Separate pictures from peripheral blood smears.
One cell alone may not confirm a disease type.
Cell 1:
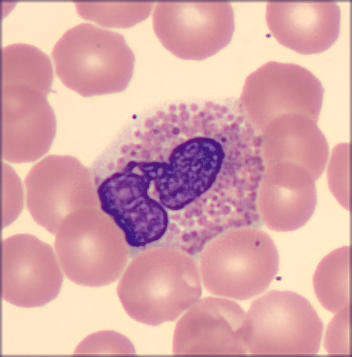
Eosinophil.
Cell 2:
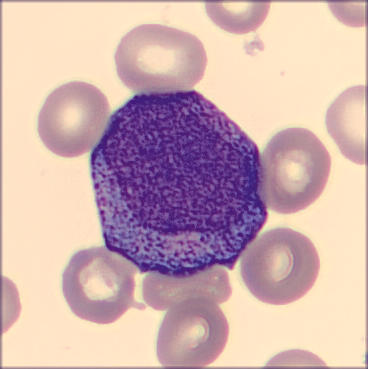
Promyelocyte.
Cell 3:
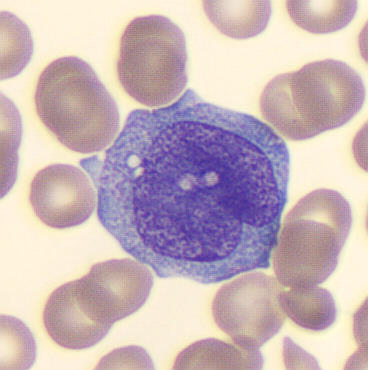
Monoblast.
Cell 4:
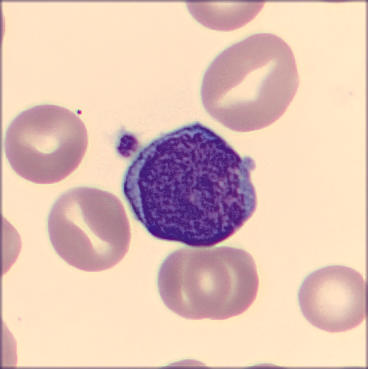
Myeloblast.